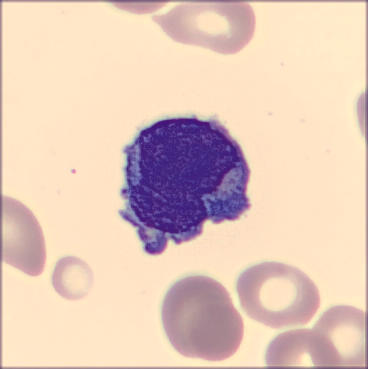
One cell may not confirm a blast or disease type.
Microscope photo of a blood film.
The cell is an acute promyelocytic leukemia (AML-M3) cell.